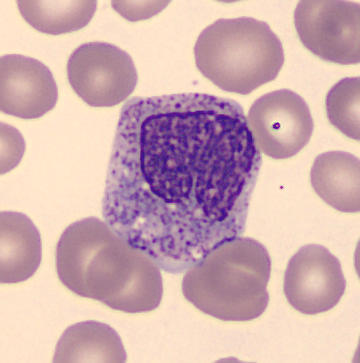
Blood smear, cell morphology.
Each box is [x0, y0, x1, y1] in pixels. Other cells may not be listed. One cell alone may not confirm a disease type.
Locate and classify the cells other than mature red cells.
Metamyelocyte: [99, 87, 263, 273]